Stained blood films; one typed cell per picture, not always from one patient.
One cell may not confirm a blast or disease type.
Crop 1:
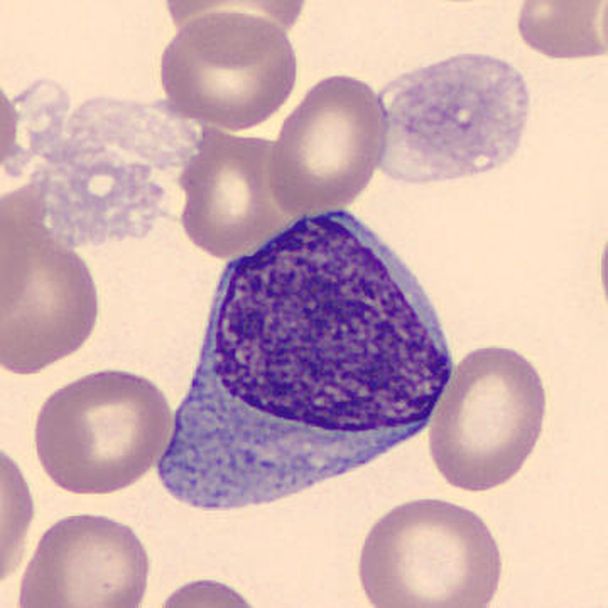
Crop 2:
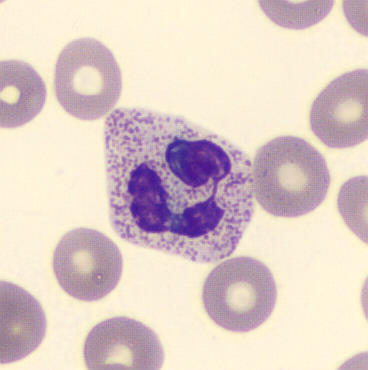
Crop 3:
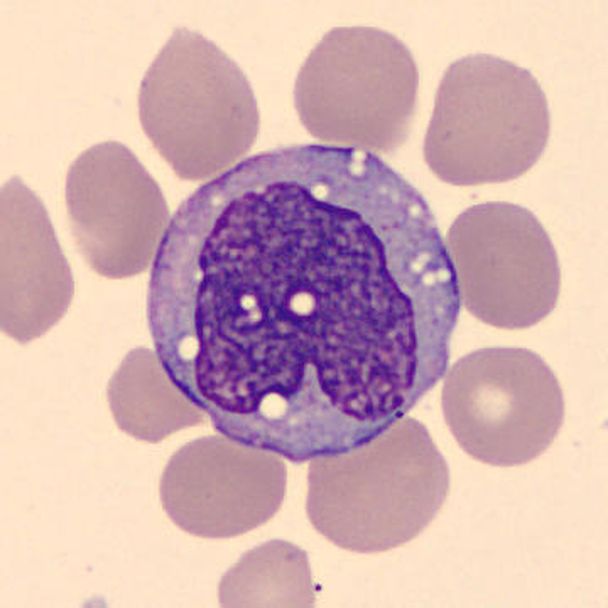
Crop 1: monoblast
Crop 2: neutrophil
Crop 3: monoblast